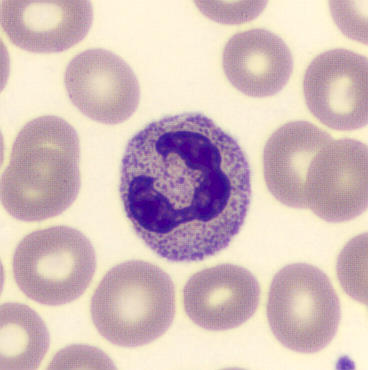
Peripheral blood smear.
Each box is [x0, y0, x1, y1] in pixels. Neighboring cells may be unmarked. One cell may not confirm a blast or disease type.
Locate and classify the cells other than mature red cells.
Neutrophil: [116, 109, 256, 264]